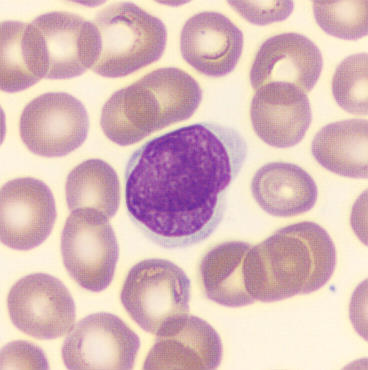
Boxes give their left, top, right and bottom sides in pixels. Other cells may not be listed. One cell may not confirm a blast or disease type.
Blood smear, cell morphology.
Sézary cell: left=121, top=121, right=241, bottom=250